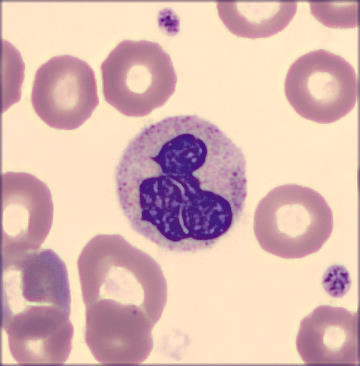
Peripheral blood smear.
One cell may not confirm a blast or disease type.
Neutrophil.